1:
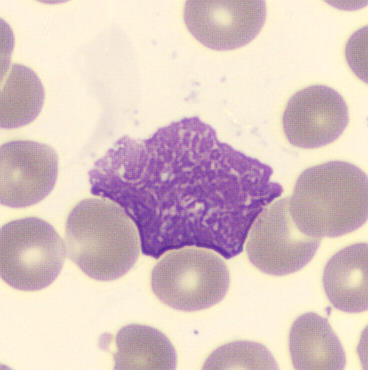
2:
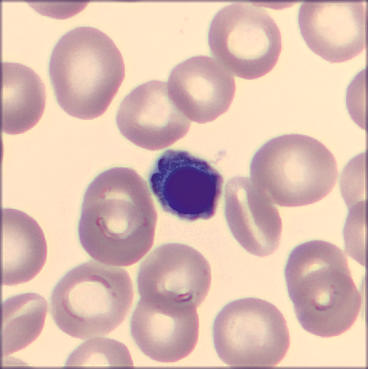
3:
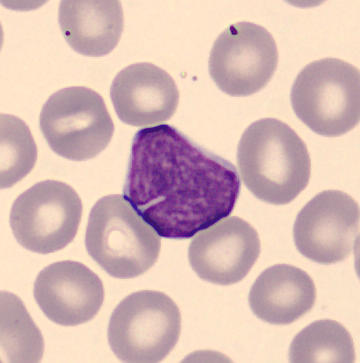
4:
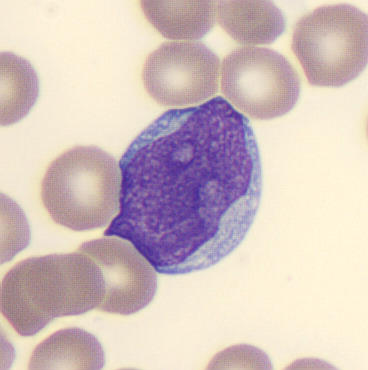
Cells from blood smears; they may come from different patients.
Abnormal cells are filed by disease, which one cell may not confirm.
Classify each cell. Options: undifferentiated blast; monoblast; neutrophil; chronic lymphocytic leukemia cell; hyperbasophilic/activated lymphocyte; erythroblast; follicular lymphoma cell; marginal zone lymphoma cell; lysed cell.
1: lysed cell
2: erythroblast
3: follicular lymphoma cell
4: undifferentiated blast